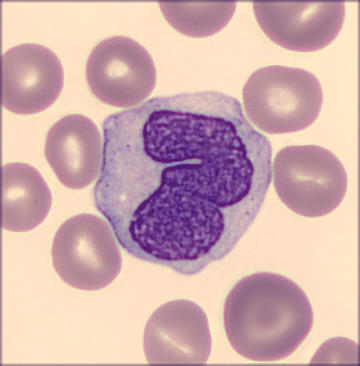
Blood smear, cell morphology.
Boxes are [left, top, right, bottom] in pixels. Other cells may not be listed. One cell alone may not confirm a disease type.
Monocyte: [93, 86, 272, 278]